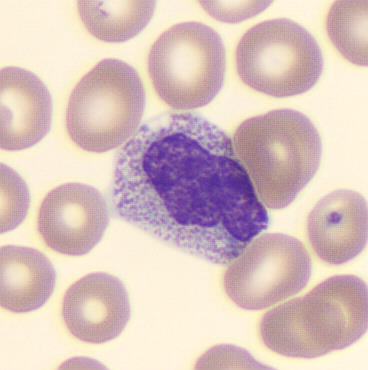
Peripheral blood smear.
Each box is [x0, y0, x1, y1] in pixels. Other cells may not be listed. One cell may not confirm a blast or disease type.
[106, 108, 271, 265]: metamyelocyte